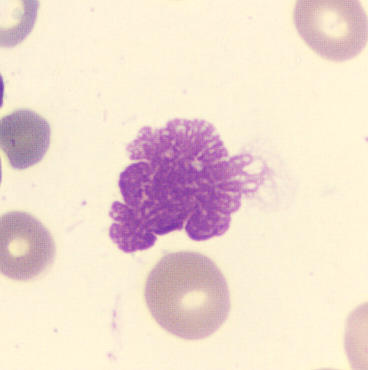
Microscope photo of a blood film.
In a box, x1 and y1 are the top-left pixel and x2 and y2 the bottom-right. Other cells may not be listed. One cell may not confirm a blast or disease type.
Lysed cell: x1=109 y1=115 x2=245 y2=253